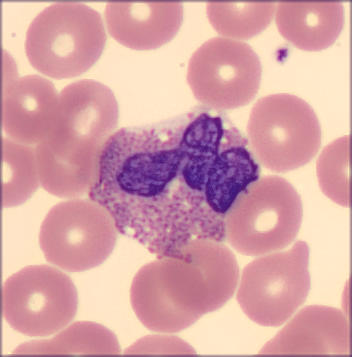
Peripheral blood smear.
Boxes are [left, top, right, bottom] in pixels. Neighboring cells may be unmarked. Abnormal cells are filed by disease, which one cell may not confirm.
Eosinophil: [88, 107, 260, 260]